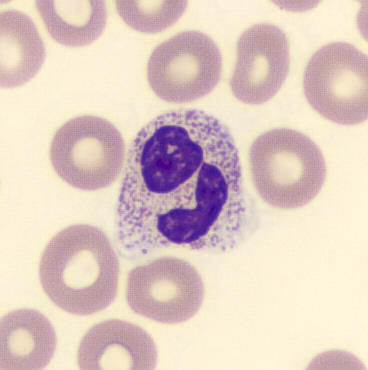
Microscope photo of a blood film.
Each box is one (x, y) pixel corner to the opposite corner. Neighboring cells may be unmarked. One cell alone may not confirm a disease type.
Neutrophil: (116, 103) to (247, 256)